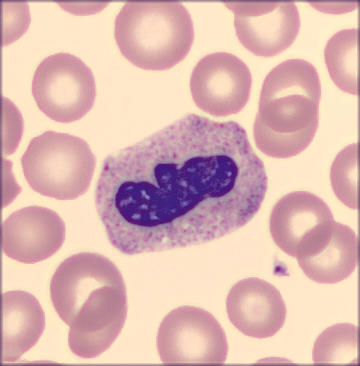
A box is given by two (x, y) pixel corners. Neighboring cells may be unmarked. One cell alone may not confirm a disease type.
Blood smear, cell morphology.
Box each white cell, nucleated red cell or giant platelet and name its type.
Neutrophil: (92, 113)-(268, 256)